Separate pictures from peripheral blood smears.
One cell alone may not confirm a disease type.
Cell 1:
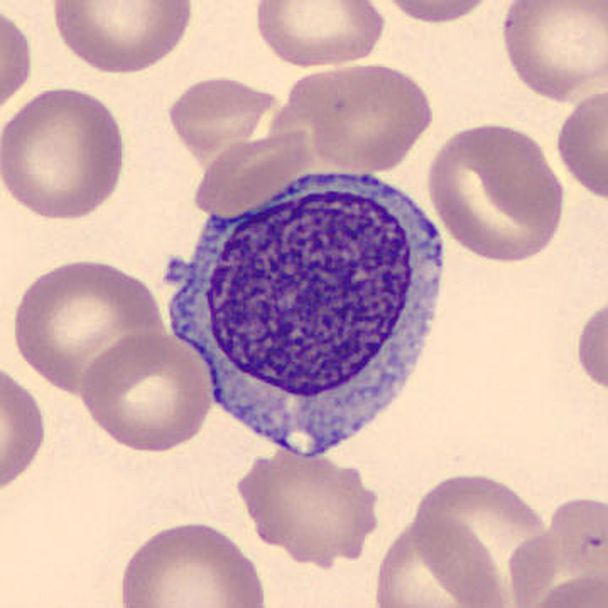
Myeloblast.
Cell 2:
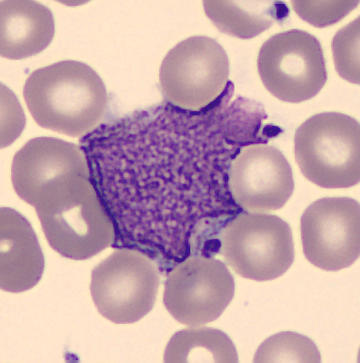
Lysed cell.
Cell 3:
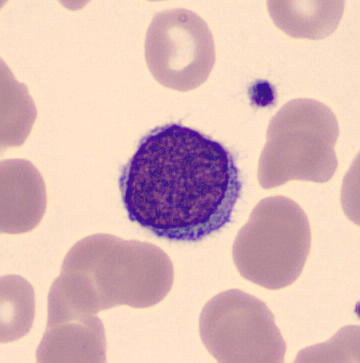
Marginal zone lymphoma cell.
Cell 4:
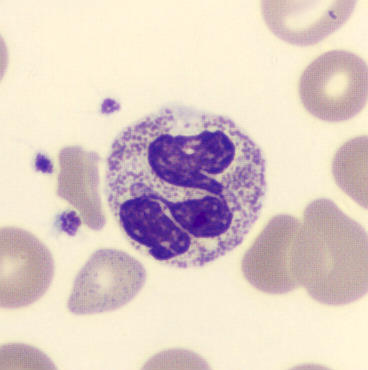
Neutrophil.